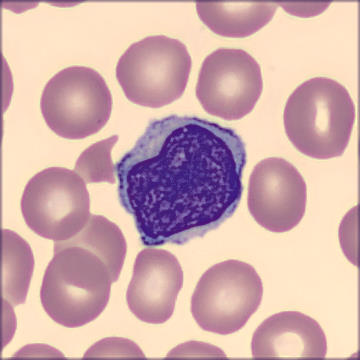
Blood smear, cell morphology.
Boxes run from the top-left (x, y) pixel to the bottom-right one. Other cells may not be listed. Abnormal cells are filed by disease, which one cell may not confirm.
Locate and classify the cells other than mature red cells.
Chronic lymphocytic leukemia cell: (116, 112) to (249, 247)